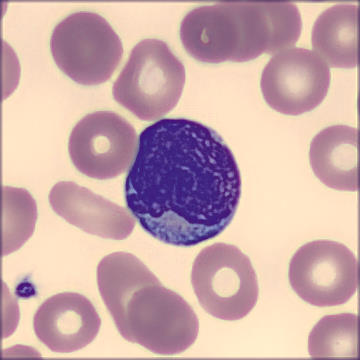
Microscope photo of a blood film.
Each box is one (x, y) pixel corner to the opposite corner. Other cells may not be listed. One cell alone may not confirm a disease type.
(123, 115) to (244, 248): undifferentiated blast